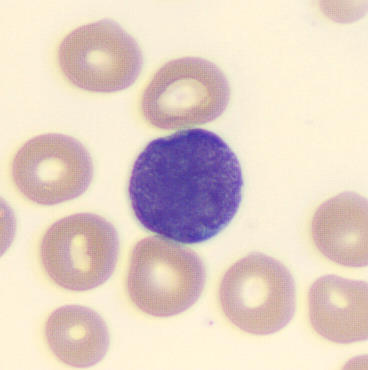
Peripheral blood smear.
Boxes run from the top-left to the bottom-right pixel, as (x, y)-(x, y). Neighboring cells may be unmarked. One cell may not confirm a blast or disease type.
Undifferentiated blast: (125, 122)-(250, 248)